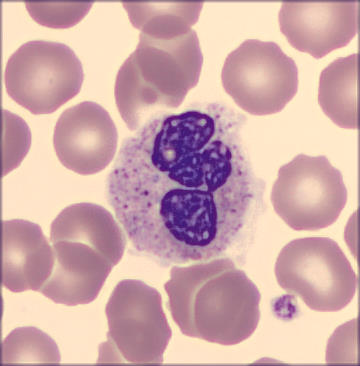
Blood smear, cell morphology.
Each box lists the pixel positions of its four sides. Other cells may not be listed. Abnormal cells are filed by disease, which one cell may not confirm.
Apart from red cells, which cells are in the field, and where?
Neutrophil: left=106, top=103, right=254, bottom=266